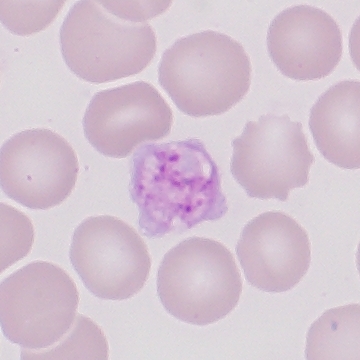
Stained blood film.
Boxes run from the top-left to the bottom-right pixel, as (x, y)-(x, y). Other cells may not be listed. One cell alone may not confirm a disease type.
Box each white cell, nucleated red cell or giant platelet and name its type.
Giant platelet: (127, 136)-(226, 238)